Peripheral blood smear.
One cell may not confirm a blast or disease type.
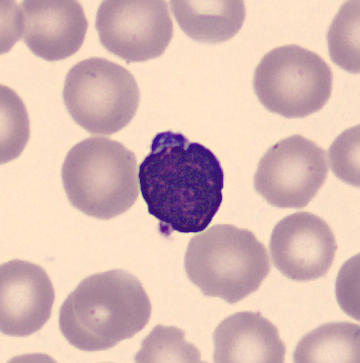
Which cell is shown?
This is a lymphocyte.